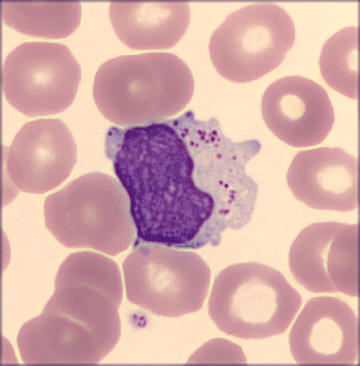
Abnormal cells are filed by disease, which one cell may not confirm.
Peripheral blood smear.
This is a large granular lymphocyte.